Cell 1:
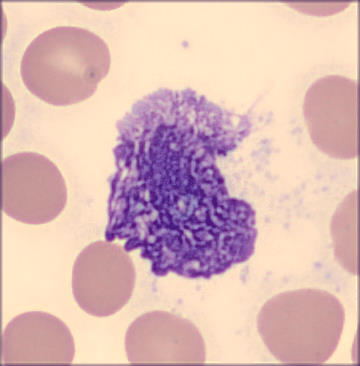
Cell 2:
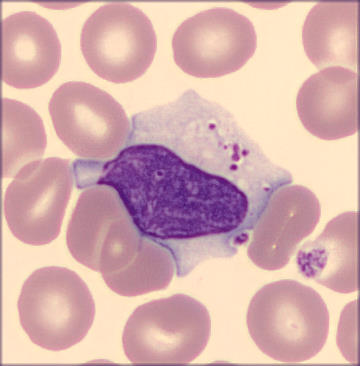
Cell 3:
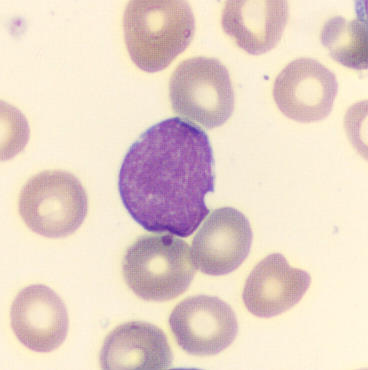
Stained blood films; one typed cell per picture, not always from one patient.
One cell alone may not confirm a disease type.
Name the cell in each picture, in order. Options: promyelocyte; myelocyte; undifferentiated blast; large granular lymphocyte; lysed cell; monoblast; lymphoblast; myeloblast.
Cell 1: lysed cell
Cell 2: large granular lymphocyte
Cell 3: lymphoblast